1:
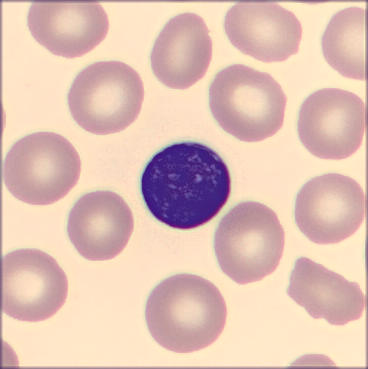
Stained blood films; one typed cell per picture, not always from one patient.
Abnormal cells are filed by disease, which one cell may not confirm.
Chronic lymphocytic leukemia cell.
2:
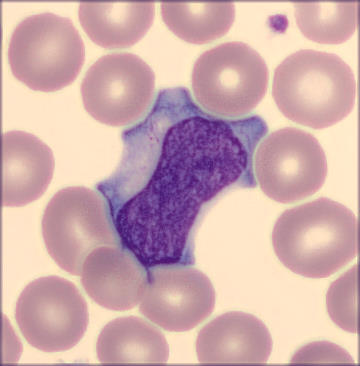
Hyperbasophilic/activated lymphocyte.
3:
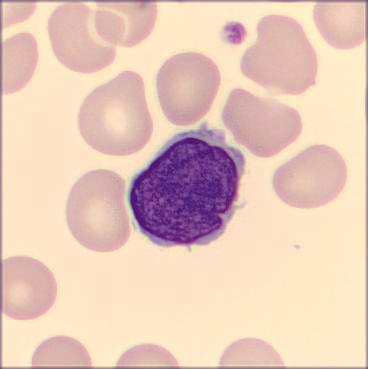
Sézary cell.
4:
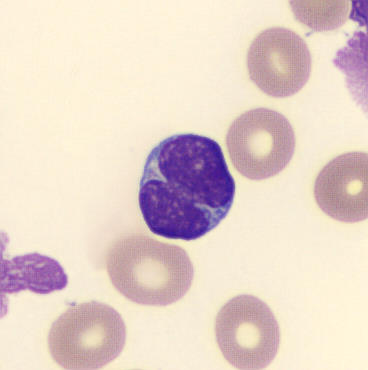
Mantle cell lymphoma cell.
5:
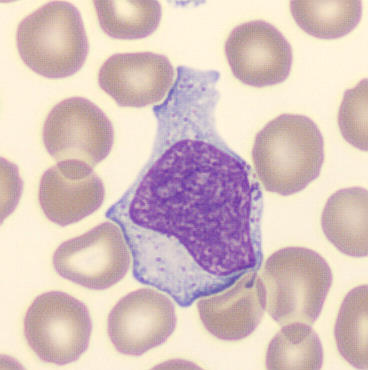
Hyperbasophilic/activated lymphocyte.
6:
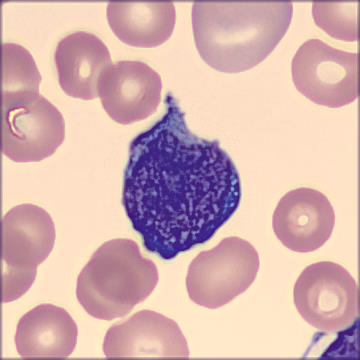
Lymphoblast.